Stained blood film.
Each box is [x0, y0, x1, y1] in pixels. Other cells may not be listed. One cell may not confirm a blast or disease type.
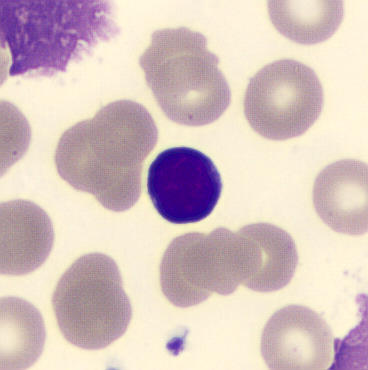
[0, 7, 135, 60]: lysed cell
[145, 144, 222, 224]: chronic lymphocytic leukemia cell